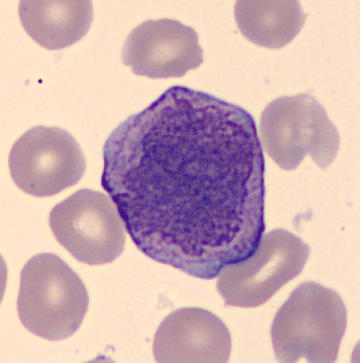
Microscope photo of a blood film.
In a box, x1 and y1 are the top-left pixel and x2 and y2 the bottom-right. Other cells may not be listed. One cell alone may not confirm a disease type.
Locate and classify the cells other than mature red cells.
Acute promyelocytic leukemia (AML-M3) cell: x1=99 y1=83 x2=265 y2=280